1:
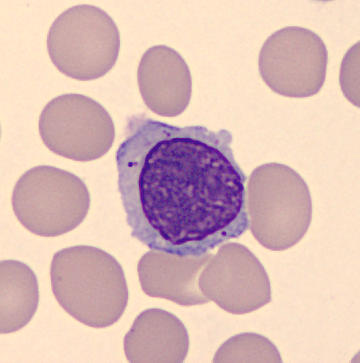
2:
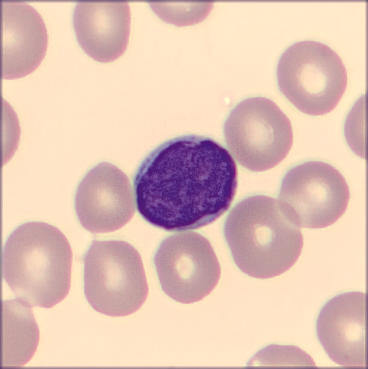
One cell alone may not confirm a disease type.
Cells from blood smears; they may come from different patients.
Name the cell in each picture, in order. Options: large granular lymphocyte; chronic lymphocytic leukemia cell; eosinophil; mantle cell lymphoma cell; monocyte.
1: large granular lymphocyte
2: chronic lymphocytic leukemia cell